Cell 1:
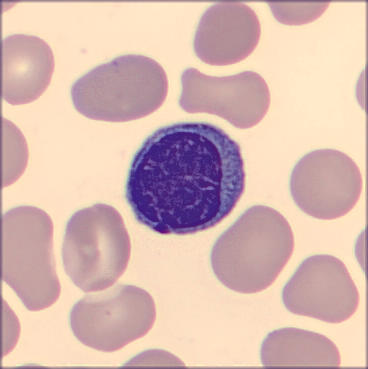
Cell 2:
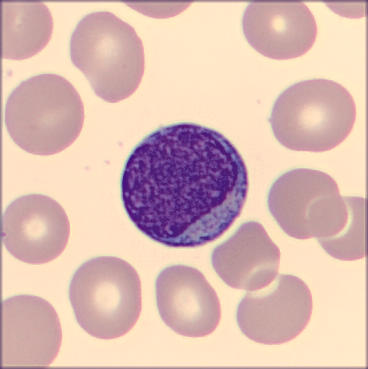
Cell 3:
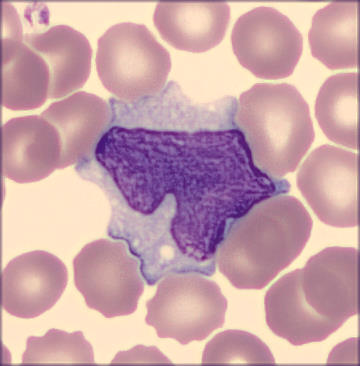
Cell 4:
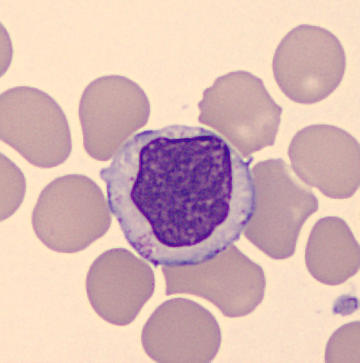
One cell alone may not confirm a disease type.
Stained blood films; one typed cell per picture, not always from one patient.
Cell 1: lymphocyte
Cell 2: chronic lymphocytic leukemia cell
Cell 3: monocyte
Cell 4: large granular lymphocyte